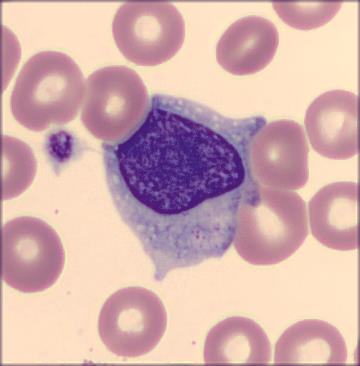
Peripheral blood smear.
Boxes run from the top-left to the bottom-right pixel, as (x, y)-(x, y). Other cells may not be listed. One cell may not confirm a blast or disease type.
Hyperbasophilic/activated lymphocyte: (97, 94)-(257, 279)